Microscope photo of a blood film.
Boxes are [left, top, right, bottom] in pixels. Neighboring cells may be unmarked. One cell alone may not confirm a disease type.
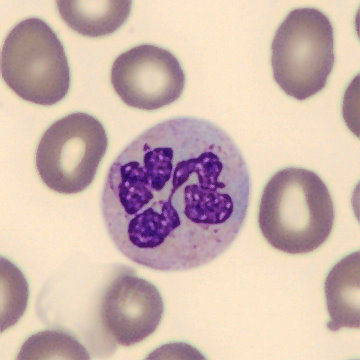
[97, 115, 254, 272]: neutrophil